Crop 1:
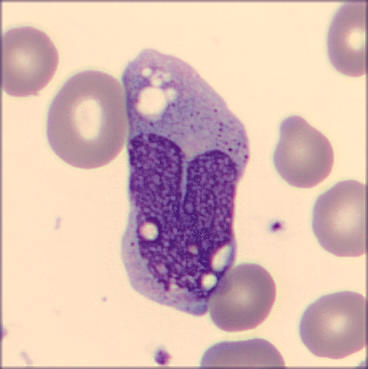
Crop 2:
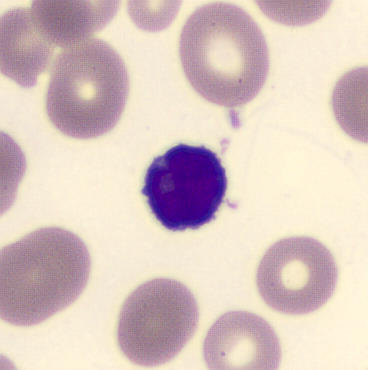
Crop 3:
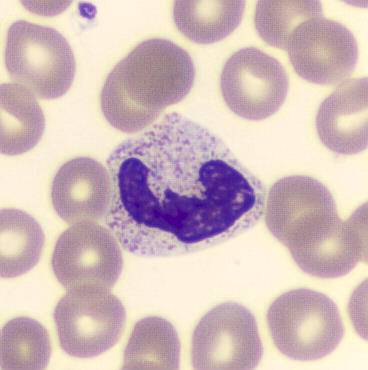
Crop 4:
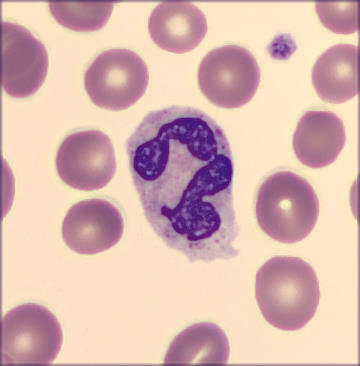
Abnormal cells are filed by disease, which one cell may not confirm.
Separate pictures from peripheral blood smears.
Crop 1: monocyte
Crop 2: lymphocyte
Crop 3: neutrophil
Crop 4: neutrophil